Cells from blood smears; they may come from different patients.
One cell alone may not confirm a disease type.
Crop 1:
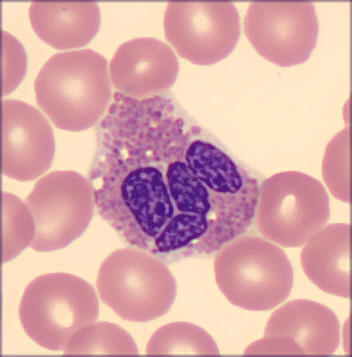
Eosinophil.
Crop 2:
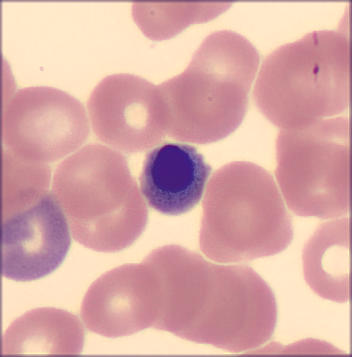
Erythroblast.
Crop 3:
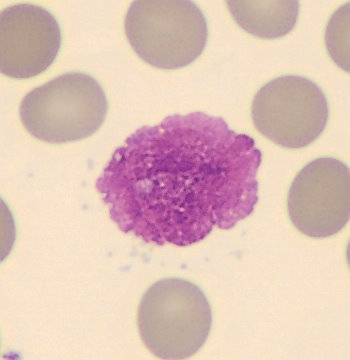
Lysed cell.
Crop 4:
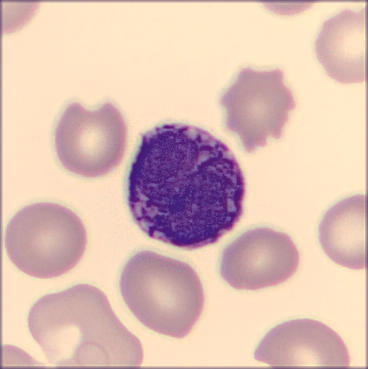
Basophil.